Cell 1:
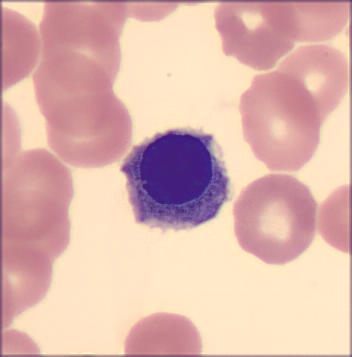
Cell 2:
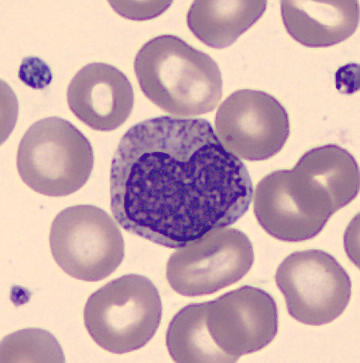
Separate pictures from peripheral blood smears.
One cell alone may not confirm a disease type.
Cell 1: erythroblast
Cell 2: metamyelocyte